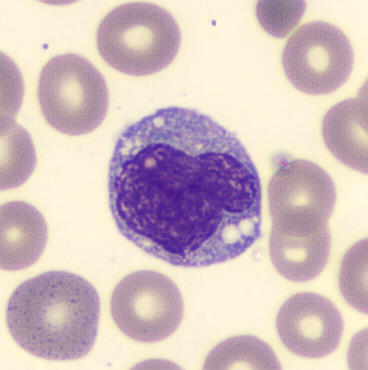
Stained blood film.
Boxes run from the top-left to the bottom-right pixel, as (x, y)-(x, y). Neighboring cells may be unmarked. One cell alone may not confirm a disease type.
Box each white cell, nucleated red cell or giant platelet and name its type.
Monocyte: (104, 105)-(265, 270)